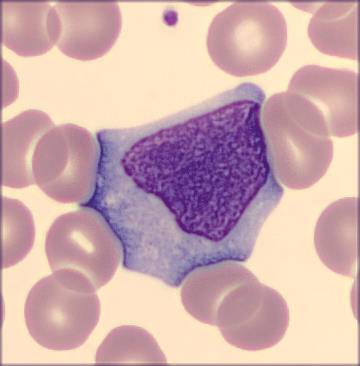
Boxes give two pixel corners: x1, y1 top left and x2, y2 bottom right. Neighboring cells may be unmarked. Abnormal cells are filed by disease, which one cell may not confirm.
Stained blood film.
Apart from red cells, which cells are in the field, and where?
Hyperbasophilic/activated lymphocyte: x1=93 y1=84 x2=281 y2=289